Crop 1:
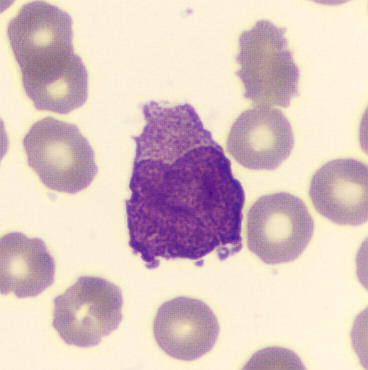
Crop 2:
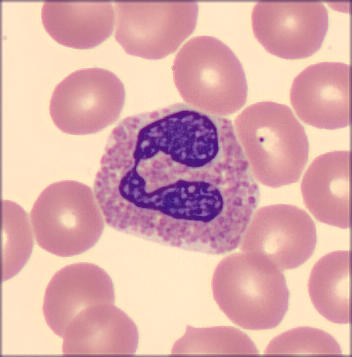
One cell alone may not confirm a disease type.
Separate pictures from peripheral blood smears.
Crop 1: acute promyelocytic leukemia (AML-M3) cell
Crop 2: eosinophil